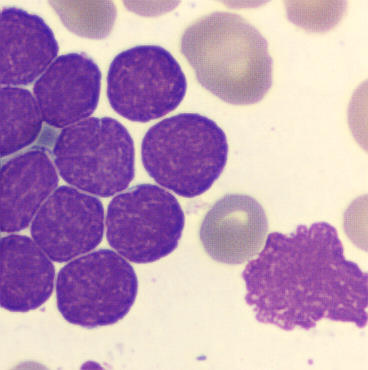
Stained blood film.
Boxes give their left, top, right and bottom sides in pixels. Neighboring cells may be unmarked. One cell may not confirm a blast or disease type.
8 cells are marked: follicular lymphoma cell (7) and lysed cell (1).
Follicular lymphoma cell: left=33, top=52, right=104, bottom=129
Follicular lymphoma cell: left=47, top=188, right=105, bottom=239
Follicular lymphoma cell: left=53, top=247, right=139, bottom=330
Follicular lymphoma cell: left=64, top=116, right=127, bottom=186
Follicular lymphoma cell: left=102, top=35, right=209, bottom=110
Follicular lymphoma cell: left=117, top=193, right=185, bottom=263
Follicular lymphoma cell: left=124, top=103, right=255, bottom=188
Lysed cell: left=248, top=212, right=362, bottom=330